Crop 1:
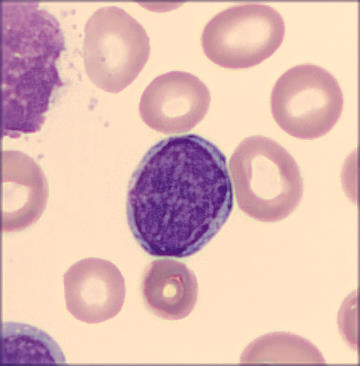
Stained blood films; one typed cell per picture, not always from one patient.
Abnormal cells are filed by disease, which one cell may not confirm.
Chronic lymphocytic leukemia cell.
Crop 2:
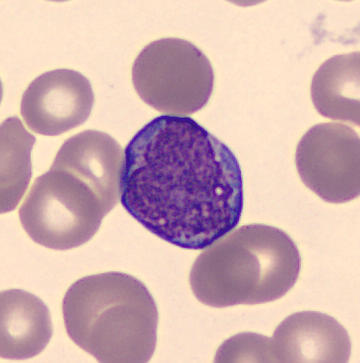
Lymphoblast.
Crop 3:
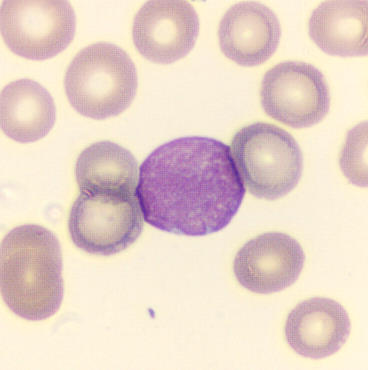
Lymphoblast.